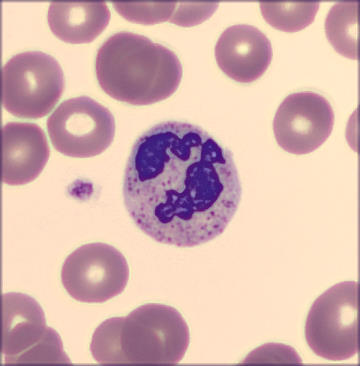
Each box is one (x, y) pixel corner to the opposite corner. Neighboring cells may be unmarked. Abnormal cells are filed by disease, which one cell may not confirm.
Microscope photo of a blood film.
Neutrophil: (122, 117) to (241, 247)